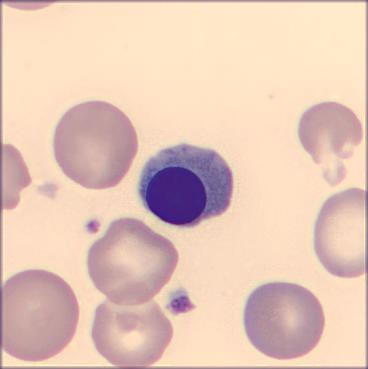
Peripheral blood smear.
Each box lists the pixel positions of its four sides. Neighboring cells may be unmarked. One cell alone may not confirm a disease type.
Erythroblast: left=136, top=143, right=235, bottom=226